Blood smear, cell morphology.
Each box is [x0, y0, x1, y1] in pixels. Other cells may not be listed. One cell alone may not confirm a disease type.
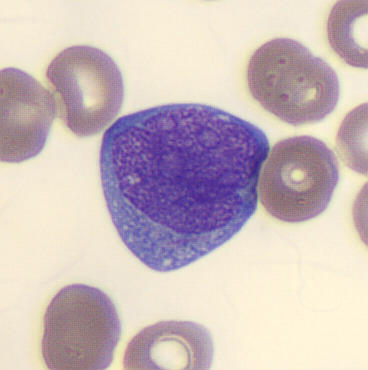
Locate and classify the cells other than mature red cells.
Myeloblast: [95, 98, 273, 275]